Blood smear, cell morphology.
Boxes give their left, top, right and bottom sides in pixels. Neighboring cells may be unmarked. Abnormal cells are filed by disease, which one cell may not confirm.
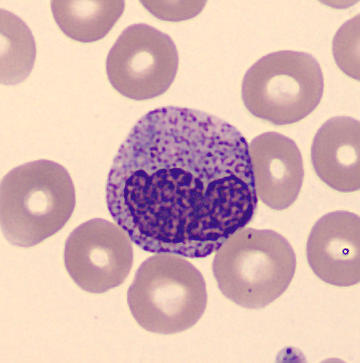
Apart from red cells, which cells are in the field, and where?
Metamyelocyte: left=104, top=102, right=258, bottom=257